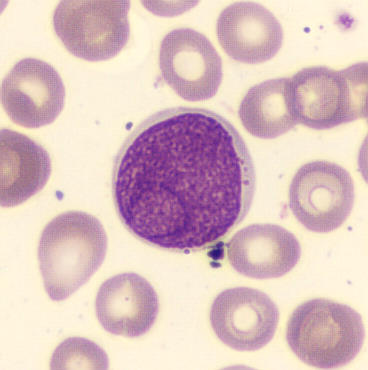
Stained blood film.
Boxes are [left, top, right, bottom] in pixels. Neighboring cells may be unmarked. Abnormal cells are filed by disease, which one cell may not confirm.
[109, 105, 254, 254]: lymphoblast